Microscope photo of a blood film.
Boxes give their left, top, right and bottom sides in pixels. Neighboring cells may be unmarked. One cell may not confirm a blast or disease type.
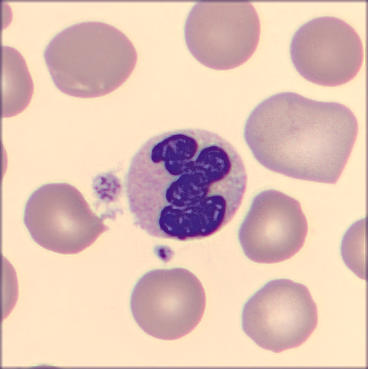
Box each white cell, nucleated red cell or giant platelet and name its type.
Neutrophil: left=126, top=124, right=247, bottom=240